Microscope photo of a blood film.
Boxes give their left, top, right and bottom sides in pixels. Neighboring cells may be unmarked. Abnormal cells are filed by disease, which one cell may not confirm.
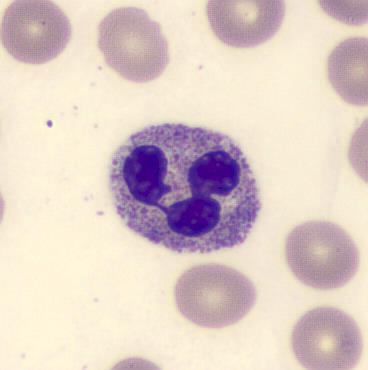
Neutrophil: left=104, top=118, right=263, bottom=258